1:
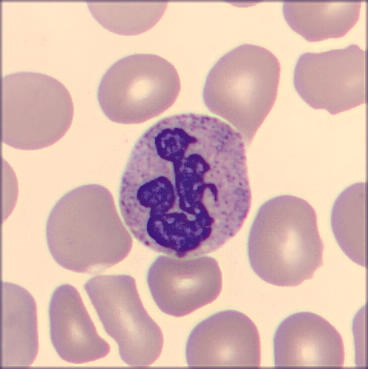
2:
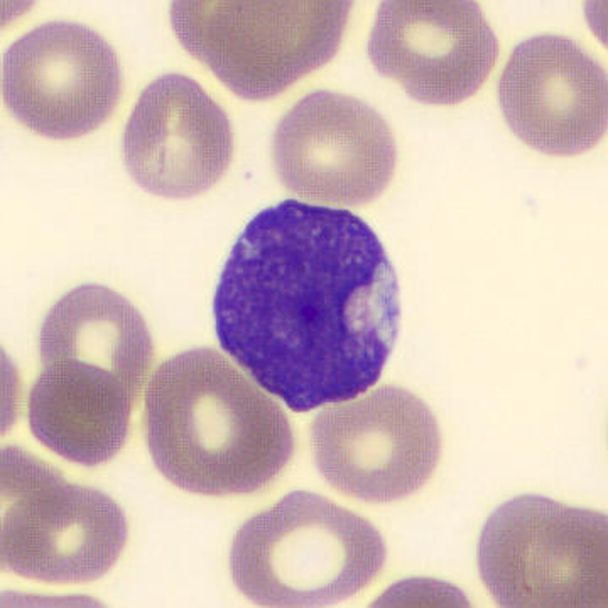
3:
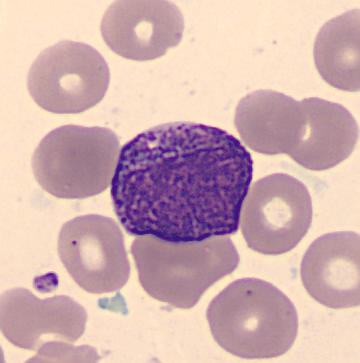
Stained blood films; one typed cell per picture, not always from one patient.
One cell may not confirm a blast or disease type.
1: neutrophil
2: myeloblast
3: promyelocyte